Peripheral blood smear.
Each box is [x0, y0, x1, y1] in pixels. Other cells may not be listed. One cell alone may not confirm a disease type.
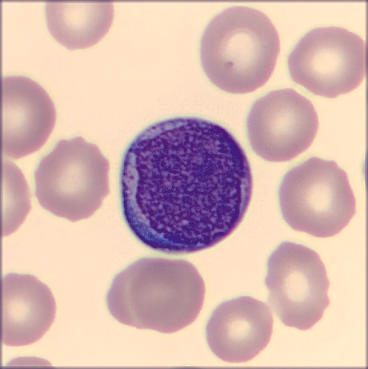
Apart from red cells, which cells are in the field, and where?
Myeloblast: [116, 114, 255, 256]